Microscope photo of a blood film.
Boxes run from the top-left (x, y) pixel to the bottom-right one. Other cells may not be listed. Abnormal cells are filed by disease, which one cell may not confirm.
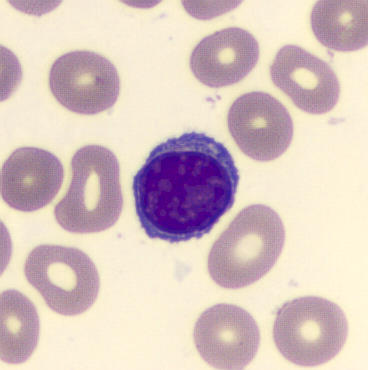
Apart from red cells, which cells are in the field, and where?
Lymphocyte: (131, 127) to (241, 243)